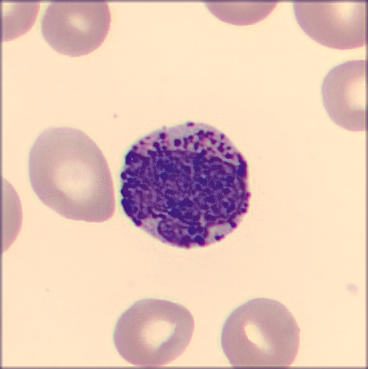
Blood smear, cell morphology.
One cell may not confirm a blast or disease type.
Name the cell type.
Basophil.